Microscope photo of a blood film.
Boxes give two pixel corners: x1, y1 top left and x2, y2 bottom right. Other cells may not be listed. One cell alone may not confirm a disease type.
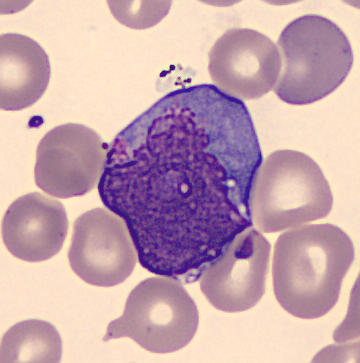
x1=98 y1=84 x2=262 y2=283: lymphoblast